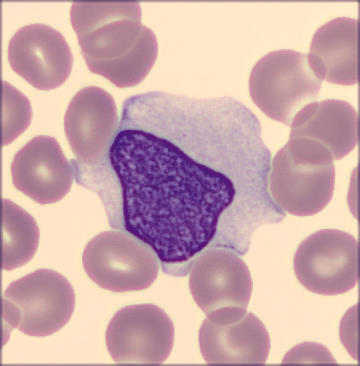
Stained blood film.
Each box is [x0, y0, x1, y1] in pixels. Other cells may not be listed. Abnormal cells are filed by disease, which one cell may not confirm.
[93, 92, 279, 278]: monocyte